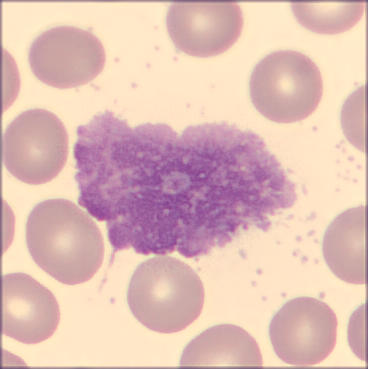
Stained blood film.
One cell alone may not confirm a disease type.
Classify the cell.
The cell is a lysed cell.